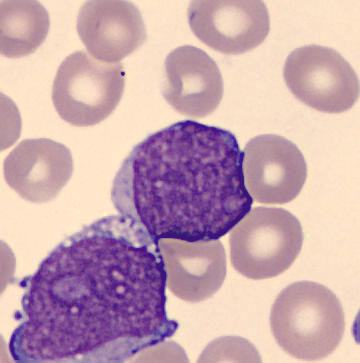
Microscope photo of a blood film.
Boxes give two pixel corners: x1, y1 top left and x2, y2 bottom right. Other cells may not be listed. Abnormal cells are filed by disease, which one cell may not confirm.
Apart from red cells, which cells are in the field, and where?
Lymphoblast: x1=10 y1=212 x2=177 y2=363
Lymphoblast: x1=109 y1=118 x2=253 y2=246